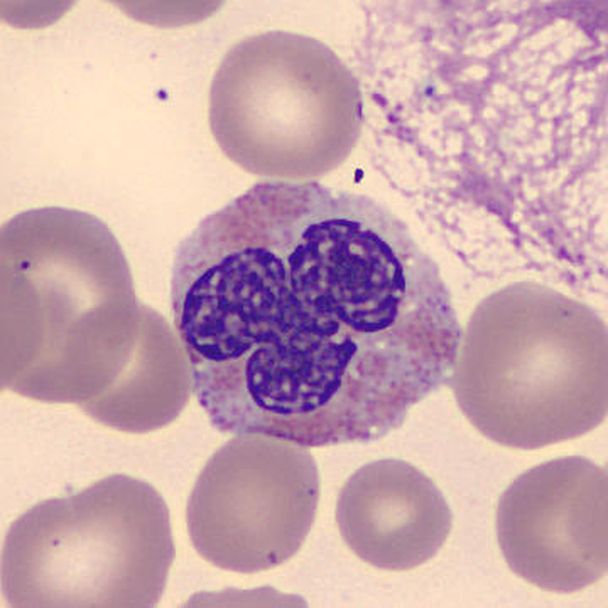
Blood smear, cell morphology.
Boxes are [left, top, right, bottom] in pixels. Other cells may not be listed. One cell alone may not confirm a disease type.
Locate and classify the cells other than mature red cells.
Eosinophil: [167, 174, 462, 452]